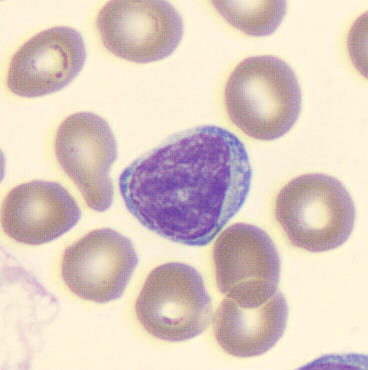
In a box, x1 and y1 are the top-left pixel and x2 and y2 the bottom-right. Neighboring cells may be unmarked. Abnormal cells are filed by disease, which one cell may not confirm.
Microscope photo of a blood film.
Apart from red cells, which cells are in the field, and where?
Chronic lymphocytic leukemia cell: x1=116 y1=121 x2=257 y2=249
Chronic lymphocytic leukemia cell: x1=270 y1=349 x2=367 y2=370